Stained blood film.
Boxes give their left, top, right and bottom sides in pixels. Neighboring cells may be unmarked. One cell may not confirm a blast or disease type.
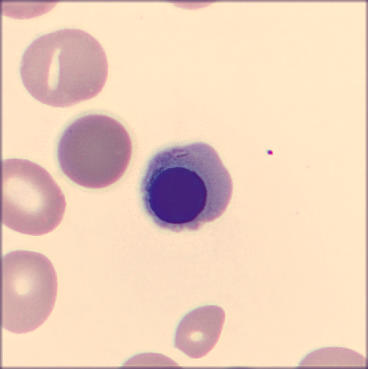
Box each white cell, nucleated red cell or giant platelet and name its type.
Erythroblast: left=139, top=140, right=232, bottom=233